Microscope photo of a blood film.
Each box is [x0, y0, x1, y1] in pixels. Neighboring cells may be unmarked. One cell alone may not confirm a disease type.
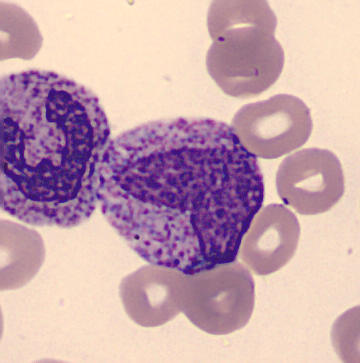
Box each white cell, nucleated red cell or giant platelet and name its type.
Neutrophil: [0, 67, 115, 229]
Metamyelocyte: [95, 114, 265, 274]